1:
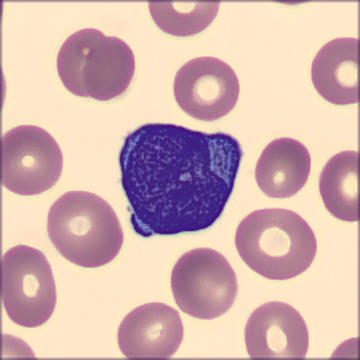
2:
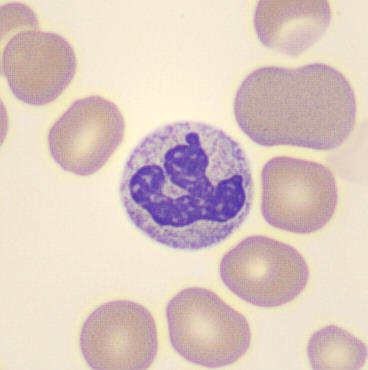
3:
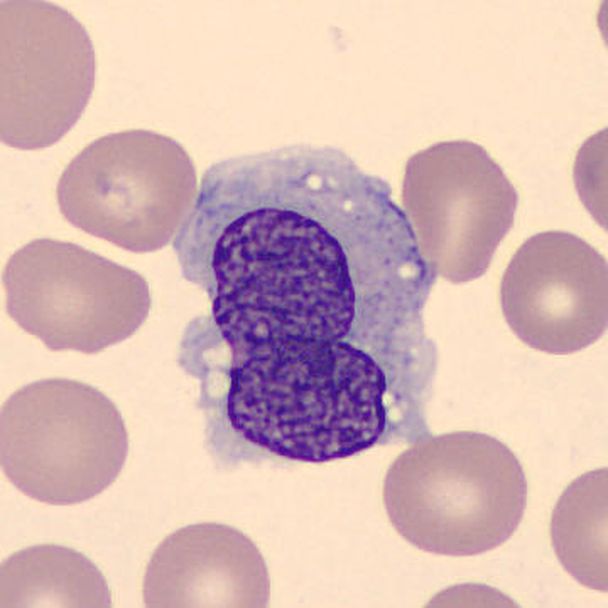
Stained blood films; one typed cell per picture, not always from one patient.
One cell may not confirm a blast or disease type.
1: acute promyelocytic leukemia (AML-M3) cell
2: neutrophil
3: monocyte